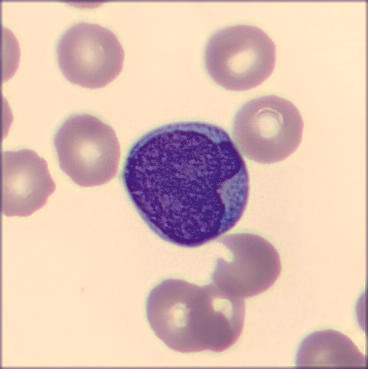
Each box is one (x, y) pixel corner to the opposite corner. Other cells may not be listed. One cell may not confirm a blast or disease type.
Microscope photo of a blood film.
(121, 118) to (251, 248): undifferentiated blast